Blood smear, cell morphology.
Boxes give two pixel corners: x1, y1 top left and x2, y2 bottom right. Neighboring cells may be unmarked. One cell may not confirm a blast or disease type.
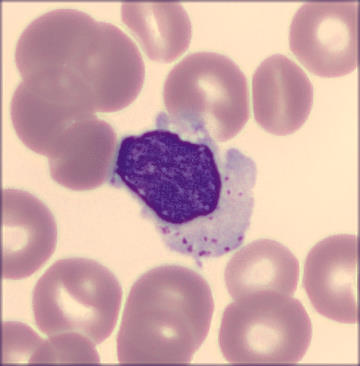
Large granular lymphocyte: x1=111 y1=113 x2=255 y2=261